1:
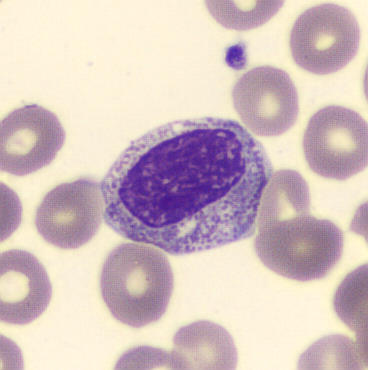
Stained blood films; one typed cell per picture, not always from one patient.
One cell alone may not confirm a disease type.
Myelocyte.
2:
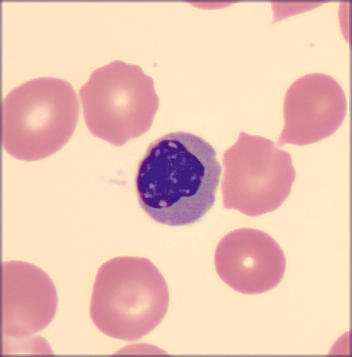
Erythroblast.
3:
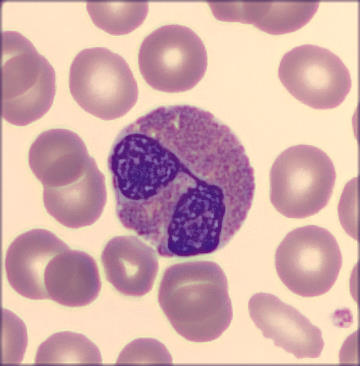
Eosinophil.